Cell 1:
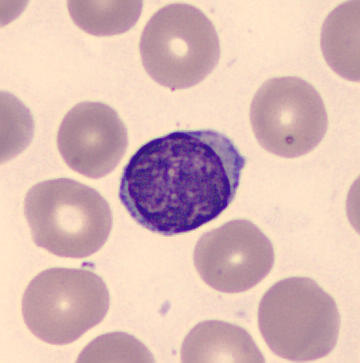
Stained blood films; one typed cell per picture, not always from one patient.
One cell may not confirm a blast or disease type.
Chronic lymphocytic leukemia cell.
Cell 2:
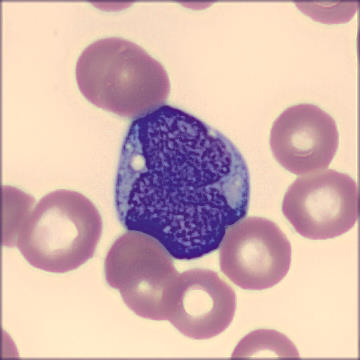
Undifferentiated blast.
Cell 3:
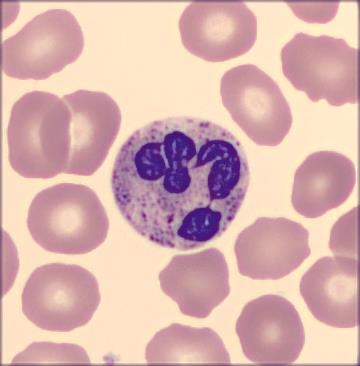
Neutrophil.